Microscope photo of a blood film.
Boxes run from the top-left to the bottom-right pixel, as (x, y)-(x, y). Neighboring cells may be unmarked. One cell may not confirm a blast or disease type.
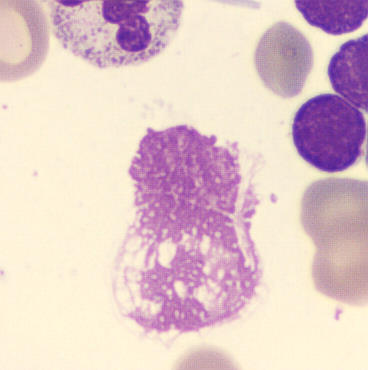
(104, 118)-(266, 345): lysed cell
(288, 97)-(368, 191): chronic lymphocytic leukemia cell